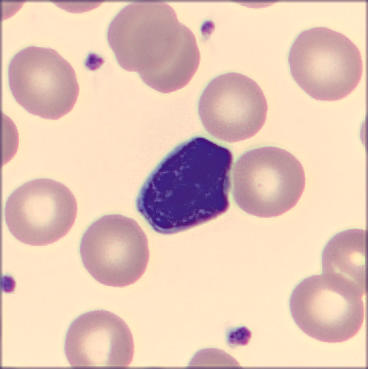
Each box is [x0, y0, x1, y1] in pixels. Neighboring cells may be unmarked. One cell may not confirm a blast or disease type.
Stained blood film.
Chronic lymphocytic leukemia cell: [134, 134, 232, 235]